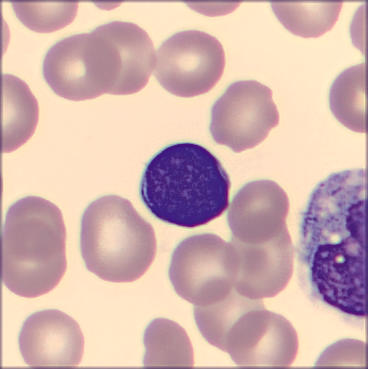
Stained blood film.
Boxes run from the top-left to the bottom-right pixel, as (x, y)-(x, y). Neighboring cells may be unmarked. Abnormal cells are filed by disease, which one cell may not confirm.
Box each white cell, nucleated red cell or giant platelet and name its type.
Follicular lymphoma cell: (137, 139)-(231, 228)
Monocyte: (290, 157)-(368, 307)